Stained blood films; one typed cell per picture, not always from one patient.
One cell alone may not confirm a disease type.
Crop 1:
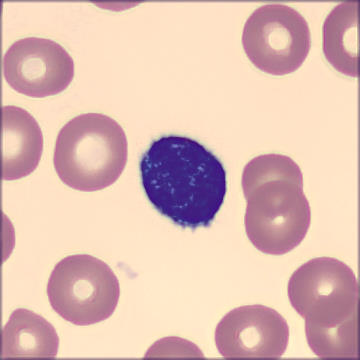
Chronic lymphocytic leukemia cell.
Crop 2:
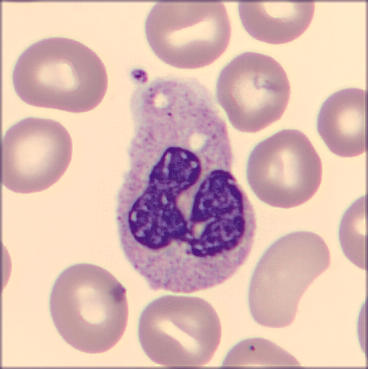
Neutrophil.